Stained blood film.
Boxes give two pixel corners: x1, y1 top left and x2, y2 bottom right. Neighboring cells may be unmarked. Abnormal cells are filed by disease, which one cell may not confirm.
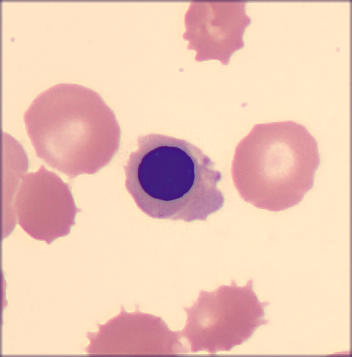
x1=124 y1=130 x2=222 y2=223: erythroblast